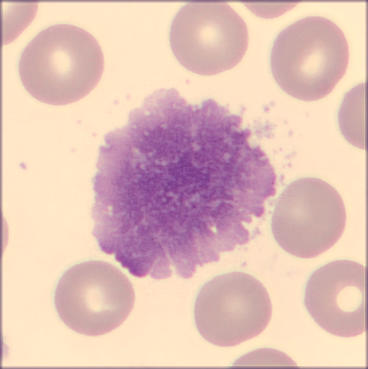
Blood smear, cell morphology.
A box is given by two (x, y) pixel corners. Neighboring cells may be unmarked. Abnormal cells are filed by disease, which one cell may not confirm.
(88, 93)-(274, 280): lysed cell